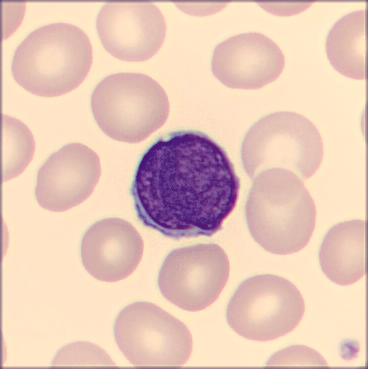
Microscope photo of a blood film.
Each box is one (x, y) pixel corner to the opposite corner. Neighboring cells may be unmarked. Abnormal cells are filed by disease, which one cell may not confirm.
Sézary cell: (130, 128) to (240, 240)